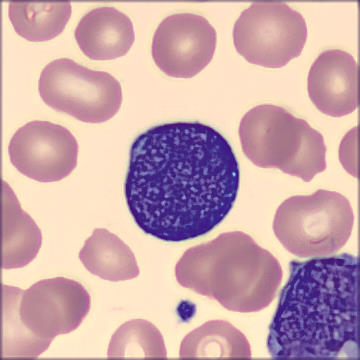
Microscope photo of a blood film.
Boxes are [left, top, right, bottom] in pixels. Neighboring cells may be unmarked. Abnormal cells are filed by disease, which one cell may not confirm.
[123, 118, 242, 244]: lymphoblast
[257, 244, 360, 360]: lymphoblast